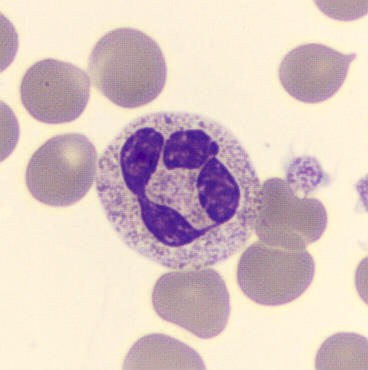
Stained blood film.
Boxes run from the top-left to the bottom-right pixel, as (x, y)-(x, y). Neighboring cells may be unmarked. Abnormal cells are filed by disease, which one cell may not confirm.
Neutrophil: (95, 106)-(261, 272)